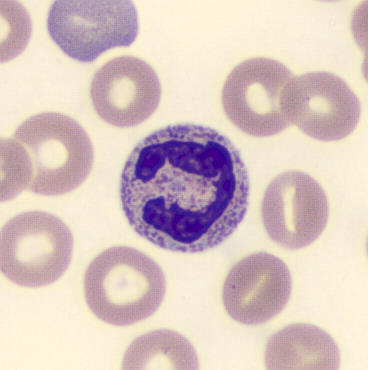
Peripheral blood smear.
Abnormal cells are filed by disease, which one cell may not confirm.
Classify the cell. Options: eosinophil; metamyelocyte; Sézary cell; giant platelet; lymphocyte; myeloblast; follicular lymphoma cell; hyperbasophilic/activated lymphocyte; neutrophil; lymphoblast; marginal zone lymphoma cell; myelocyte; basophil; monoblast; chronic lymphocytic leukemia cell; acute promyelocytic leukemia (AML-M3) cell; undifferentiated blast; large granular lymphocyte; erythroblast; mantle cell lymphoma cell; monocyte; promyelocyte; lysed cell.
Neutrophil.